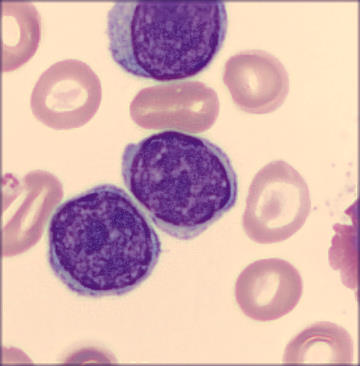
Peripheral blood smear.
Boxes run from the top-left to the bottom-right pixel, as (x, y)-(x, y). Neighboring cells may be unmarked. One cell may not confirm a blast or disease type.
Chronic lymphocytic leukemia cell: (45, 182)-(161, 300)
Chronic lymphocytic leukemia cell: (105, 0)-(228, 81)
Chronic lymphocytic leukemia cell: (121, 130)-(239, 239)
3 cells are marked: chronic lymphocytic leukemia cell (3).